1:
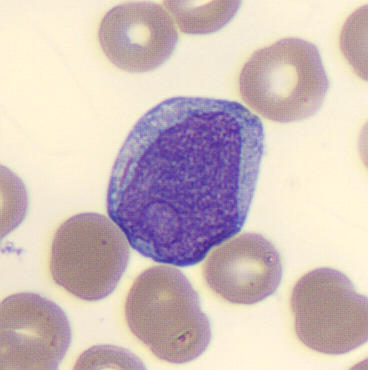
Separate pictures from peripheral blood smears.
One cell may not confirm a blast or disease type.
Myeloblast.
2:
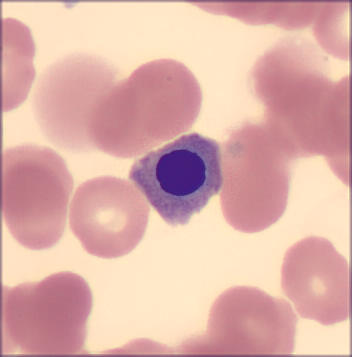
Erythroblast.
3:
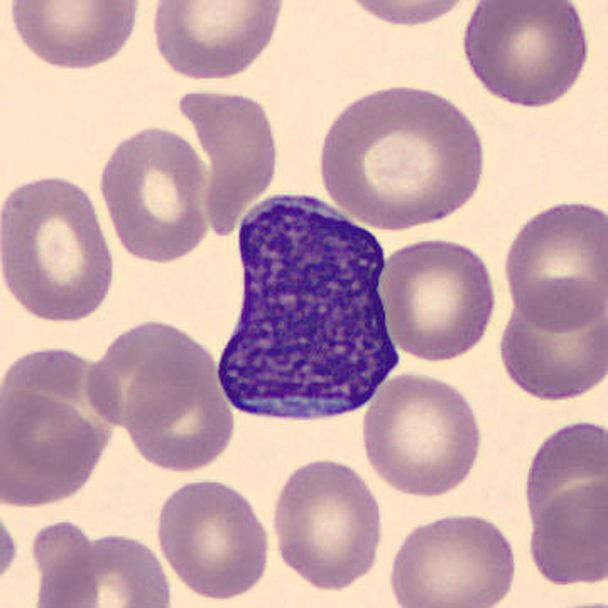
Undifferentiated blast.
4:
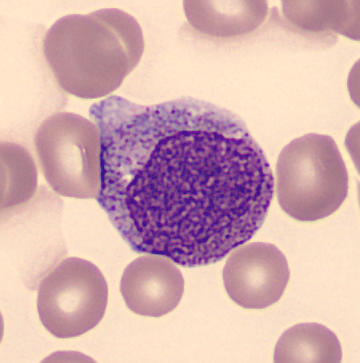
Monocyte.
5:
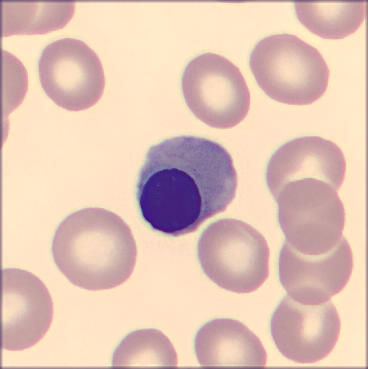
Erythroblast.
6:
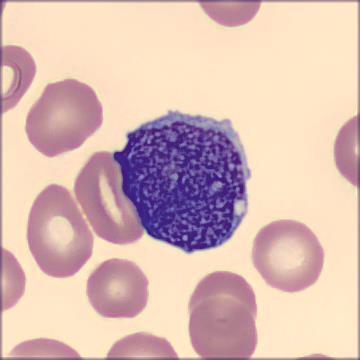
Undifferentiated blast.